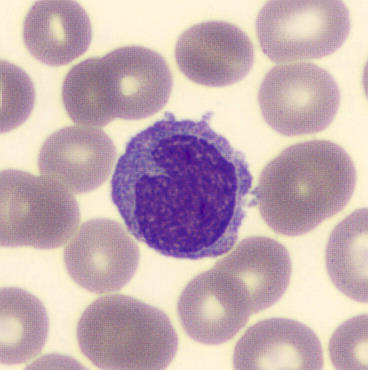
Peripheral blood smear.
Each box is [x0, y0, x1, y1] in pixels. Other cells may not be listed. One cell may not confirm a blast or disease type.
[110, 111, 251, 262]: monocyte